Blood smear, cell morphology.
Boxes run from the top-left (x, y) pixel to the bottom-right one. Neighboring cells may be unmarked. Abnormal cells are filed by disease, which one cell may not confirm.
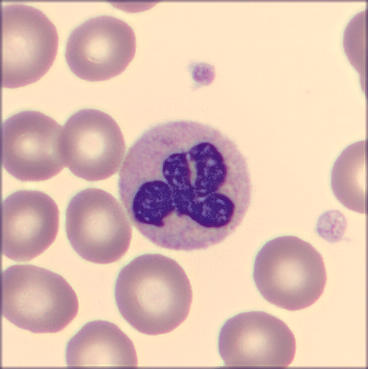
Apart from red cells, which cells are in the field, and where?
Neutrophil: (118, 119) to (253, 253)